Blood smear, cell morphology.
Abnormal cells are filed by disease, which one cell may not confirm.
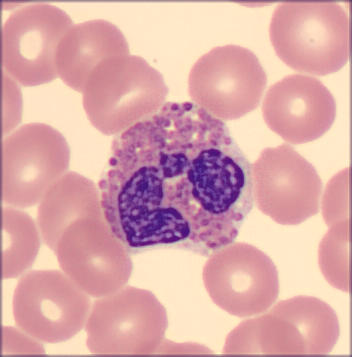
This is an eosinophil.